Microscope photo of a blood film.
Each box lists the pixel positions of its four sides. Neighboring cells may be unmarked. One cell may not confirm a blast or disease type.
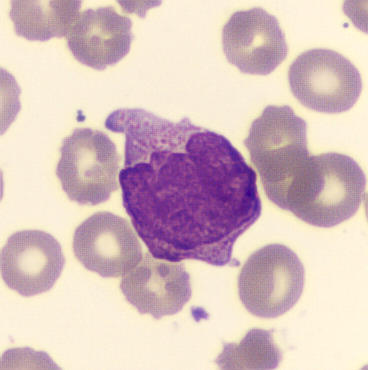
Acute promyelocytic leukemia (AML-M3) cell: left=115, top=109, right=262, bottom=266